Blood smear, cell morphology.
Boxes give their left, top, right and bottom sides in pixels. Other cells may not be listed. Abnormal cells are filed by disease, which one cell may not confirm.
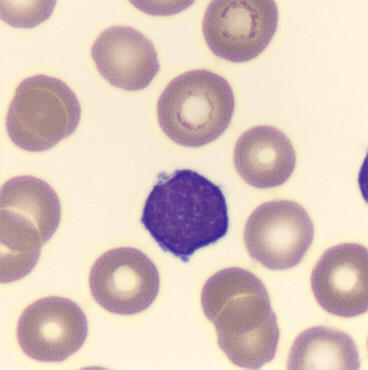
Follicular lymphoma cell: left=139, top=164, right=231, bottom=259
Follicular lymphoma cell: left=355, top=132, right=368, bottom=219